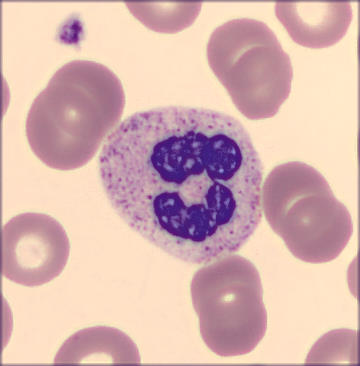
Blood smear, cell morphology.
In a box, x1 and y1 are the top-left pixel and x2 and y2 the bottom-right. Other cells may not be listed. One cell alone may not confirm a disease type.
Neutrophil: x1=97 y1=103 x2=264 y2=265